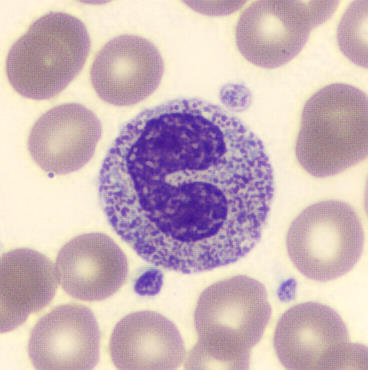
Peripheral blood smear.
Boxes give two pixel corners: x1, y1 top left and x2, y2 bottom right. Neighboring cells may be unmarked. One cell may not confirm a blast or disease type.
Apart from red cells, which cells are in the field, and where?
Metamyelocyte: x1=94 y1=94 x2=278 y2=277